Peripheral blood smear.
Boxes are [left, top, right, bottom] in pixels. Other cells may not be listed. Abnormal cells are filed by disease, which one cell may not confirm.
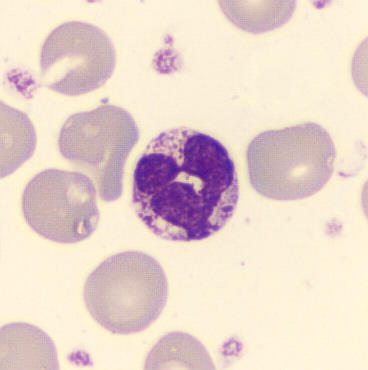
[130, 125, 240, 244]: basophil